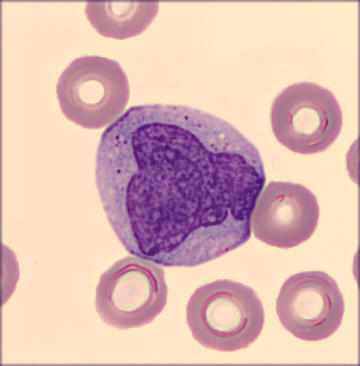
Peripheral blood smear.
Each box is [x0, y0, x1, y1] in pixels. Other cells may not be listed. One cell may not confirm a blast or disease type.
[91, 102, 266, 268]: monocyte